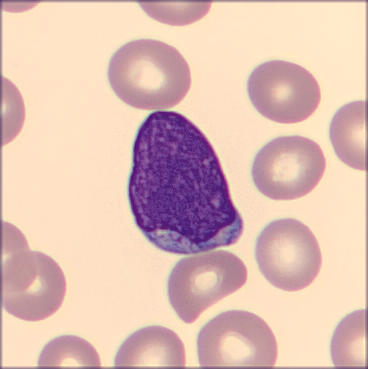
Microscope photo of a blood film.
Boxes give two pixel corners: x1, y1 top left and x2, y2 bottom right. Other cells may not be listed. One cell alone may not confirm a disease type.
Lymphoblast: x1=126 y1=107 x2=242 y2=254